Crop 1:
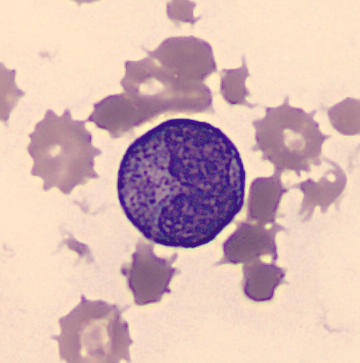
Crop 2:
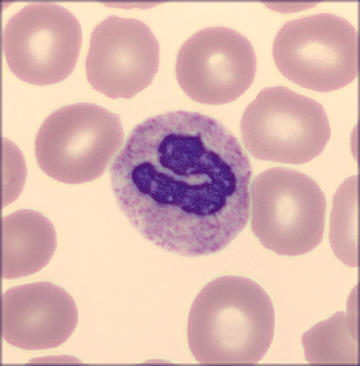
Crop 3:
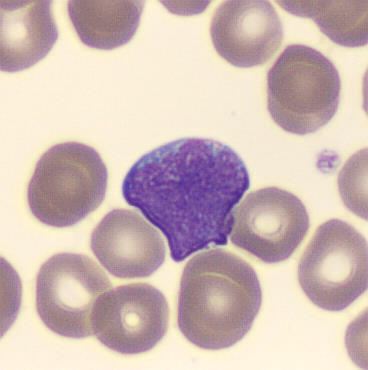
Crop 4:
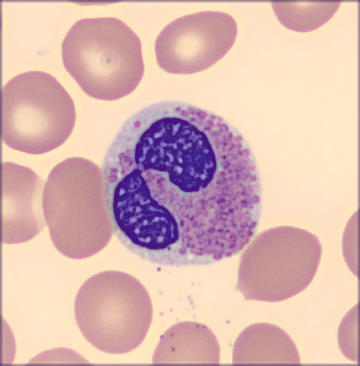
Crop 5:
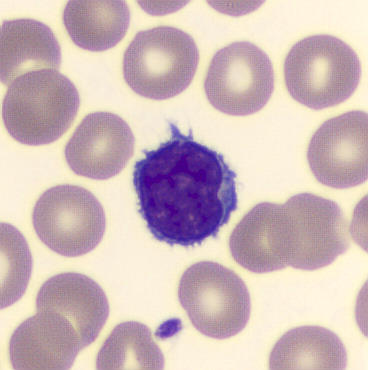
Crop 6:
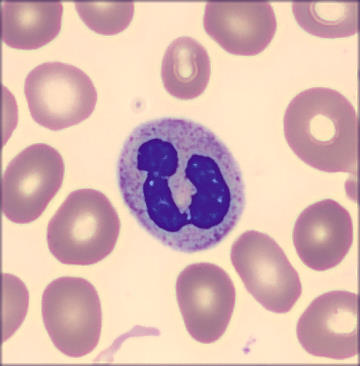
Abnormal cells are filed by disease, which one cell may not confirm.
Separate pictures from peripheral blood smears.
Crop 1: metamyelocyte
Crop 2: neutrophil
Crop 3: undifferentiated blast
Crop 4: eosinophil
Crop 5: lymphocyte
Crop 6: neutrophil